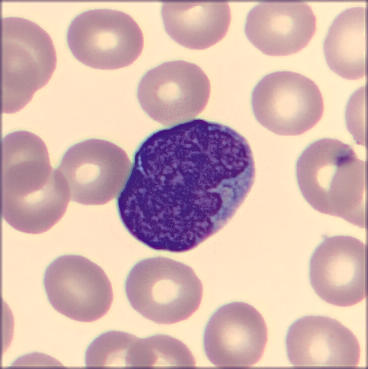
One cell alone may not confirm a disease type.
Peripheral blood smear.
Lymphoblast.